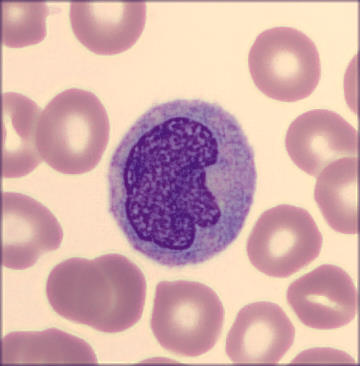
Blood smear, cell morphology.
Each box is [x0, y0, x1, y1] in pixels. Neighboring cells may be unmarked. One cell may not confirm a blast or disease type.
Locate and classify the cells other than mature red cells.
Monocyte: [106, 99, 258, 268]